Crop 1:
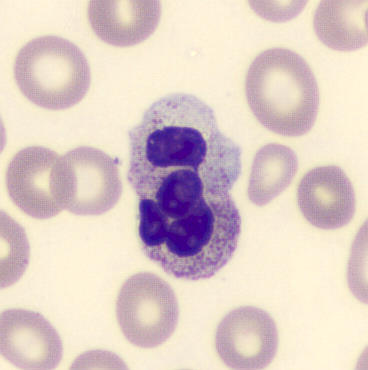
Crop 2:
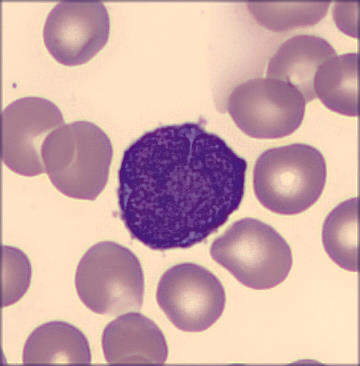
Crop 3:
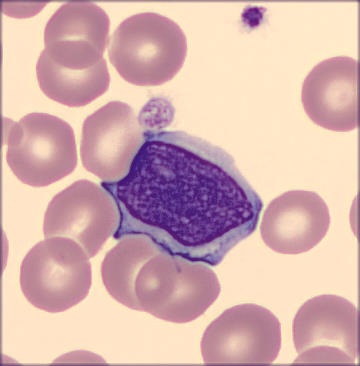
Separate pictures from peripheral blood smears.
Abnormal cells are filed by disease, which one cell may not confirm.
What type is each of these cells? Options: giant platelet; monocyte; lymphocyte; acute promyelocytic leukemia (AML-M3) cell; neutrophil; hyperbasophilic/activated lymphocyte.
Crop 1: neutrophil
Crop 2: acute promyelocytic leukemia (AML-M3) cell
Crop 3: hyperbasophilic/activated lymphocyte